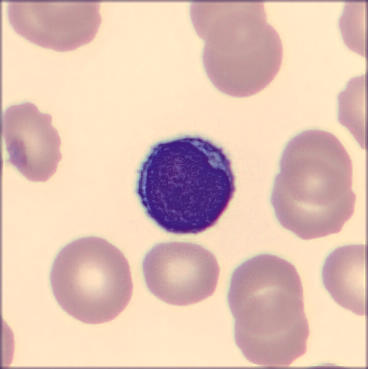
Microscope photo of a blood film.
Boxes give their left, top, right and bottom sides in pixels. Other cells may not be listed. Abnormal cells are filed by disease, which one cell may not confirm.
Chronic lymphocytic leukemia cell: left=133, top=132, right=236, bottom=235